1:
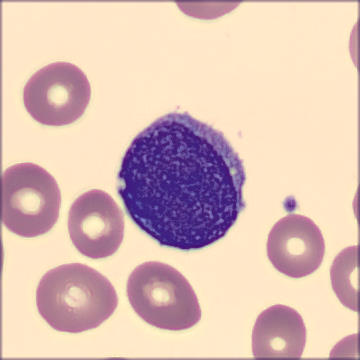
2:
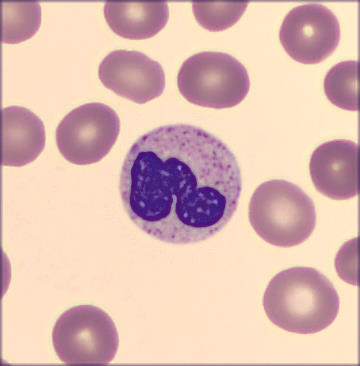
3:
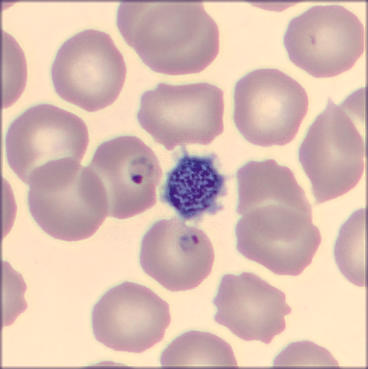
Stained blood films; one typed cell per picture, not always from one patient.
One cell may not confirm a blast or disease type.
1: acute promyelocytic leukemia (AML-M3) cell
2: neutrophil
3: giant platelet